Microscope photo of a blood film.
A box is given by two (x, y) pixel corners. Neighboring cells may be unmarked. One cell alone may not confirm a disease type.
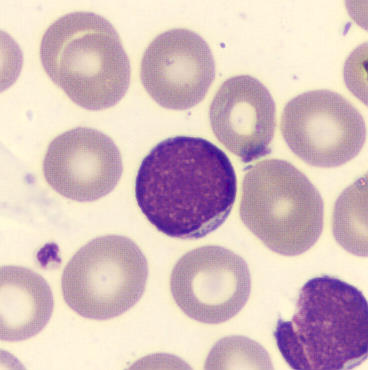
Mantle cell lymphoma cell: (133, 134)-(238, 241)
Marginal zone lymphoma cell: (258, 260)-(362, 366)